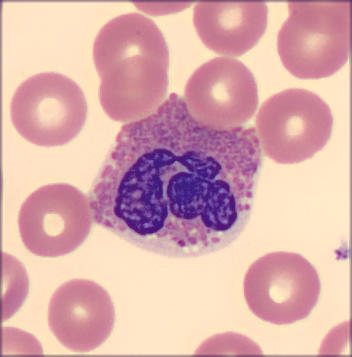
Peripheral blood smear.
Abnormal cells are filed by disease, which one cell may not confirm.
Eosinophil.